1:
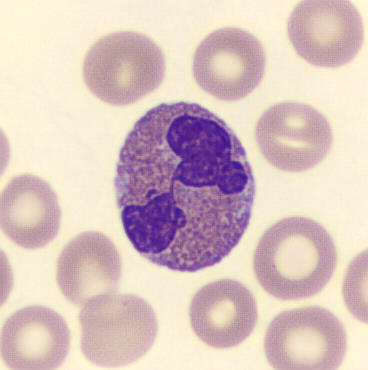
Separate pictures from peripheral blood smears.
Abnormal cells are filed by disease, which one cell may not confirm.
Eosinophil.
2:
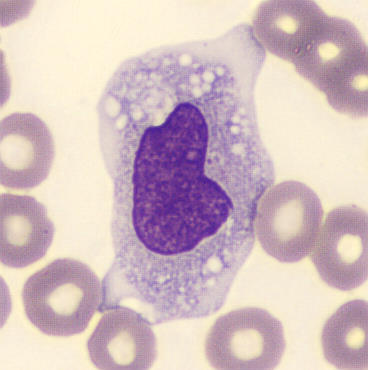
Monocyte.